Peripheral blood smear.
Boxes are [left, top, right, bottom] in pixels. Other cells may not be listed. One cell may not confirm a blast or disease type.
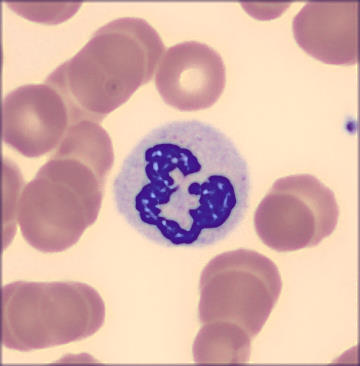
Neutrophil: [113, 118, 252, 251]